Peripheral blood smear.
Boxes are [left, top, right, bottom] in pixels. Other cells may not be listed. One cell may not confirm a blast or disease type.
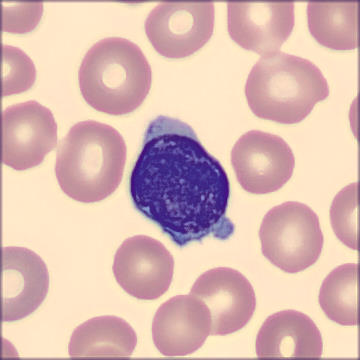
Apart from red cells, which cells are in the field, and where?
Sézary cell: [127, 115, 232, 247]